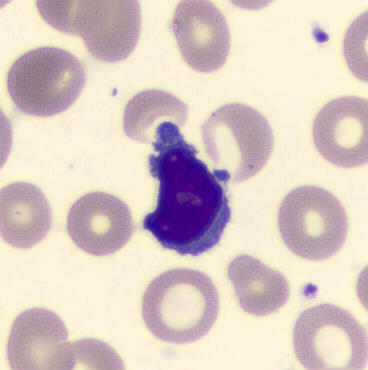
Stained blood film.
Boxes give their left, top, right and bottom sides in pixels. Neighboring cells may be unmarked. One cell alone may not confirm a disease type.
left=142, top=122, right=232, bottom=259: lymphocyte